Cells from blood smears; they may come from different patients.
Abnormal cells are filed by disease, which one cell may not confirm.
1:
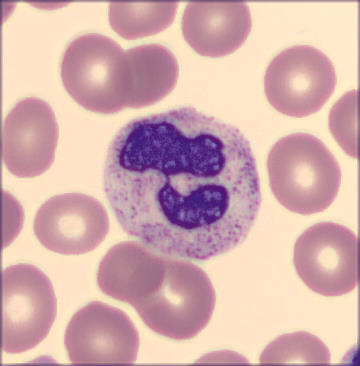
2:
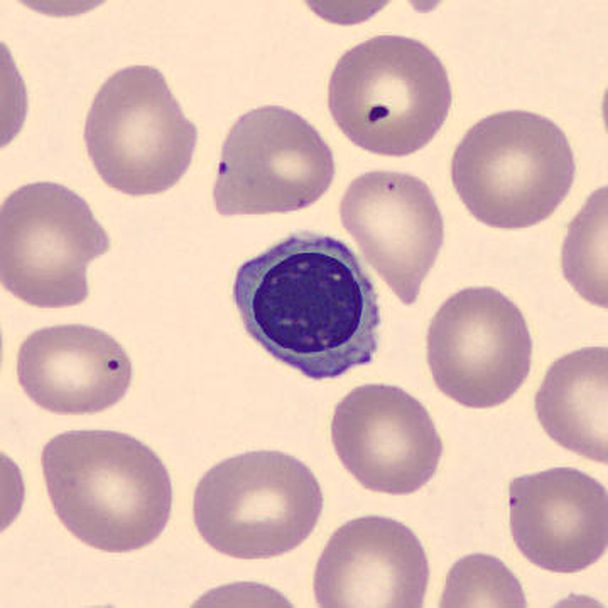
1: neutrophil
2: erythroblast